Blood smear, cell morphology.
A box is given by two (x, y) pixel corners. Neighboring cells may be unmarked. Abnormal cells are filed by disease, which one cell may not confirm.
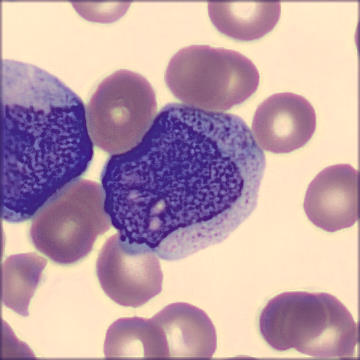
Acute promyelocytic leukemia (AML-M3) cell: (10, 47)-(74, 208)
Acute promyelocytic leukemia (AML-M3) cell: (98, 102)-(267, 261)